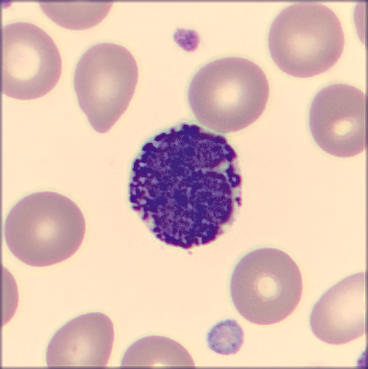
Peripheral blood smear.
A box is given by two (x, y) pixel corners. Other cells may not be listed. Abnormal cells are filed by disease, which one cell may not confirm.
(126, 121)-(243, 249): basophil